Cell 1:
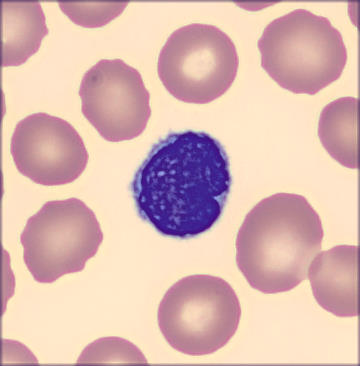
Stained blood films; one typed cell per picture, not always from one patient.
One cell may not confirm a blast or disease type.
Follicular lymphoma cell.
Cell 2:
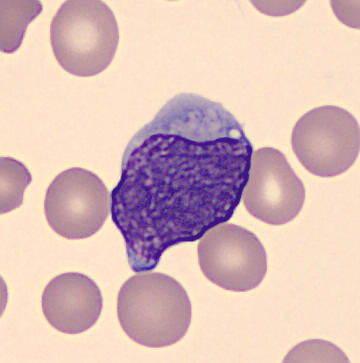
Lymphoblast.